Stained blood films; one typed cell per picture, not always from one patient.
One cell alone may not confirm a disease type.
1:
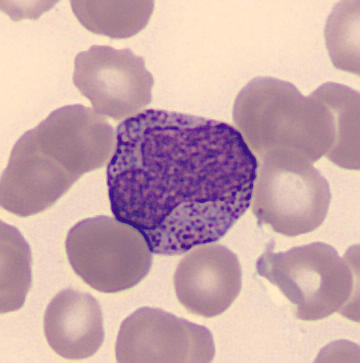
Promyelocyte.
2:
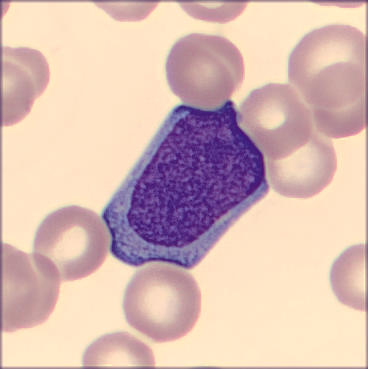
Myeloblast.
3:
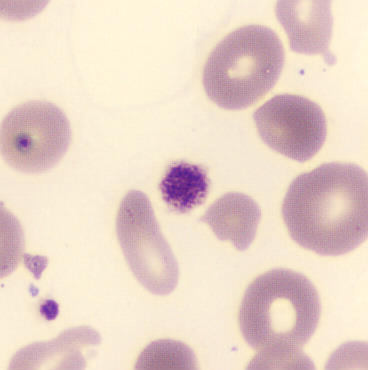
Giant platelet.
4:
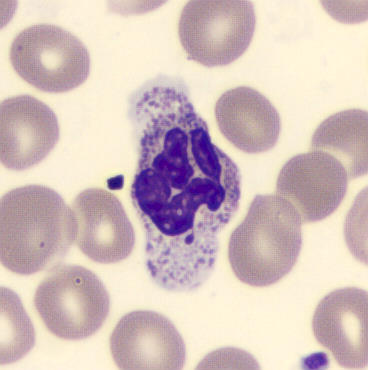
Neutrophil.